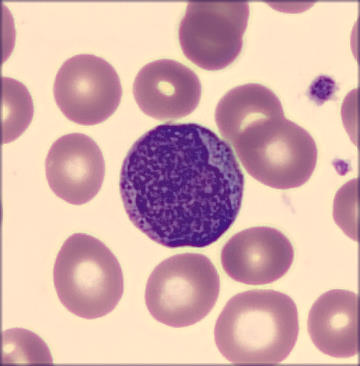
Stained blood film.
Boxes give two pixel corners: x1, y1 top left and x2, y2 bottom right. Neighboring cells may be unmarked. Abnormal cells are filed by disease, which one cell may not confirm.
x1=117 y1=121 x2=245 y2=250: myelocyte